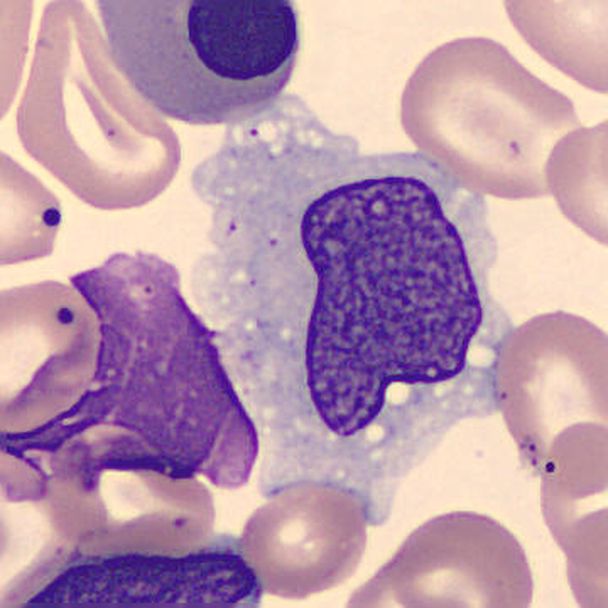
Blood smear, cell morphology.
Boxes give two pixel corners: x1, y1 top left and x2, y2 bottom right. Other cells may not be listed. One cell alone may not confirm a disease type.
Monocyte: x1=195 y1=88 x2=496 y2=522